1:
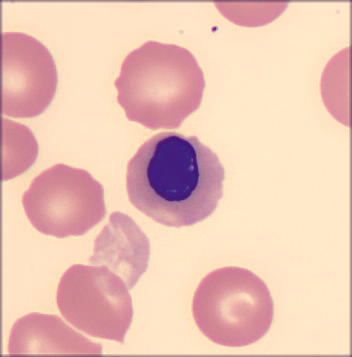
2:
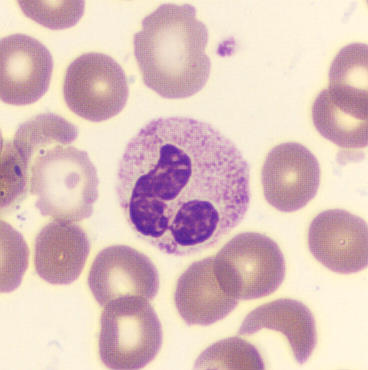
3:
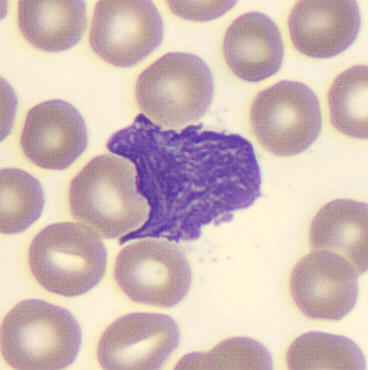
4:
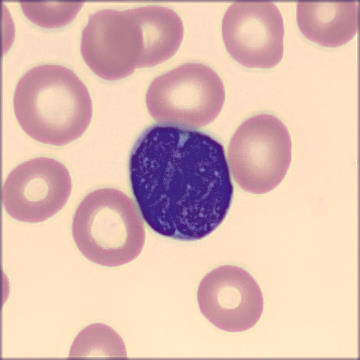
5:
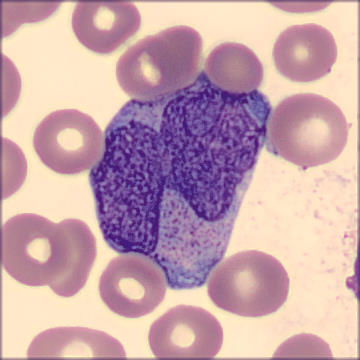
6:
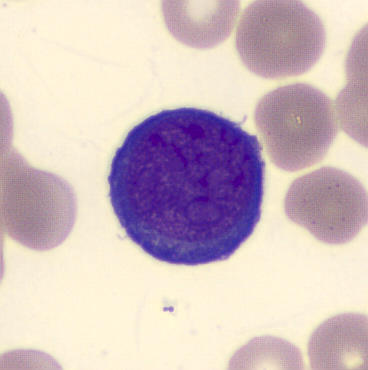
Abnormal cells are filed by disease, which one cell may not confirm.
Cells from blood smears; they may come from different patients.
1: erythroblast
2: neutrophil
3: lysed cell
4: undifferentiated blast
5: acute promyelocytic leukemia (AML-M3) cell
6: hyperbasophilic/activated lymphocyte